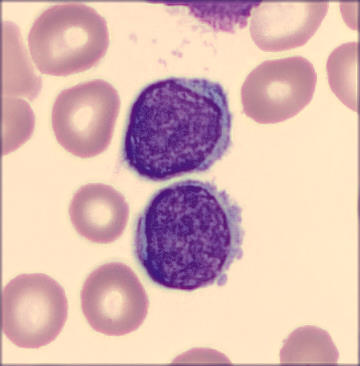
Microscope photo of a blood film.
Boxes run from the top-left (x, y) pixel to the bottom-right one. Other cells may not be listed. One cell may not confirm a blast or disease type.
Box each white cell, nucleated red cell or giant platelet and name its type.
Chronic lymphocytic leukemia cell: (120, 75) to (234, 183)
Chronic lymphocytic leukemia cell: (130, 175) to (244, 291)